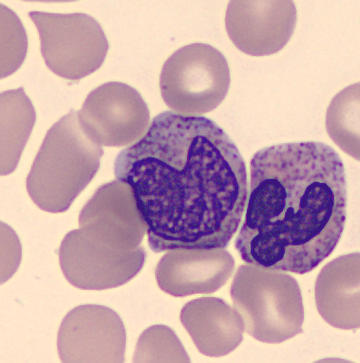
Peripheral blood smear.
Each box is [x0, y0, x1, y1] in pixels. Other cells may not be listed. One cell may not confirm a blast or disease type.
[114, 109, 250, 254]: metamyelocyte